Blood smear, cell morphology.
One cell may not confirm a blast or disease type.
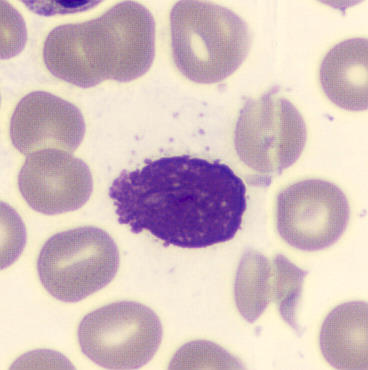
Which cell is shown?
The cell is a lysed cell.